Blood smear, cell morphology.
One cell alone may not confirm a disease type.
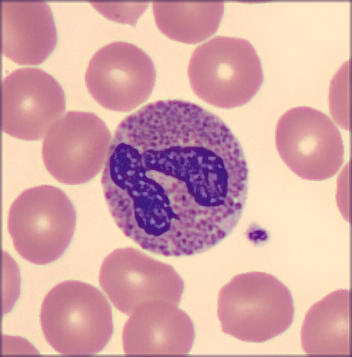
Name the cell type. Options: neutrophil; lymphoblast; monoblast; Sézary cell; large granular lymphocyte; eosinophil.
Eosinophil.